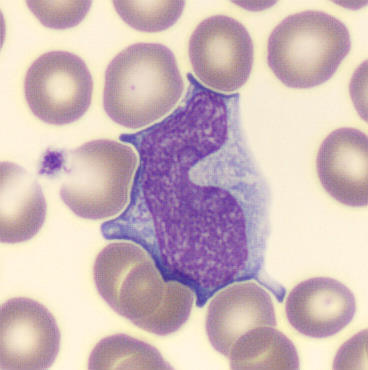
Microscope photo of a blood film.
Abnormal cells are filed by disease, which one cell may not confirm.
Hyperbasophilic/activated lymphocyte.